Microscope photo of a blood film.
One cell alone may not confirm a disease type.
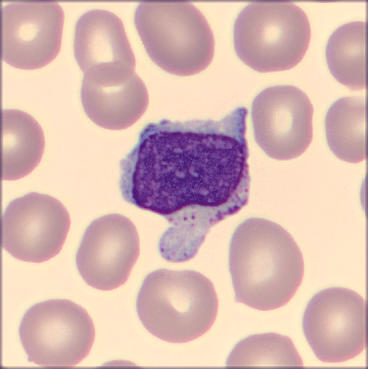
Cell type: large granular lymphocyte.